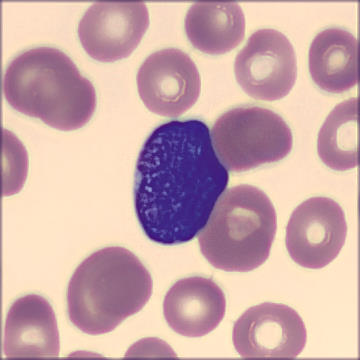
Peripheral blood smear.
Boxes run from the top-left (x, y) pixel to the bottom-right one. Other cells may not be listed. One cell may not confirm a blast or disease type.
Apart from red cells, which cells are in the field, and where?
Undifferentiated blast: (130, 117) to (228, 244)